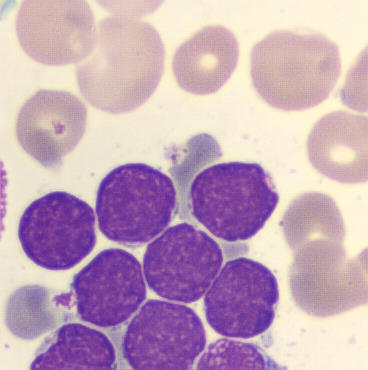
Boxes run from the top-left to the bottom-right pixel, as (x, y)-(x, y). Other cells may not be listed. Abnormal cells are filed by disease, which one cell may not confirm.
Stained blood film.
Follicular lymphoma cell: (4, 165)-(91, 276)
Follicular lymphoma cell: (96, 156)-(176, 238)
Follicular lymphoma cell: (187, 156)-(279, 241)
Follicular lymphoma cell: (197, 252)-(289, 337)
4 cells are marked: follicular lymphoma cell (4).